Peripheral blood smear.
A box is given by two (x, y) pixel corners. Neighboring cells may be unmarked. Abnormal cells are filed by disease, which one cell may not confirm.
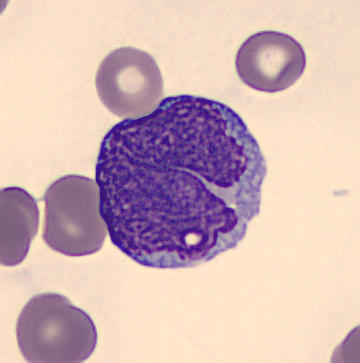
Lymphoblast: (92, 92)-(268, 272)